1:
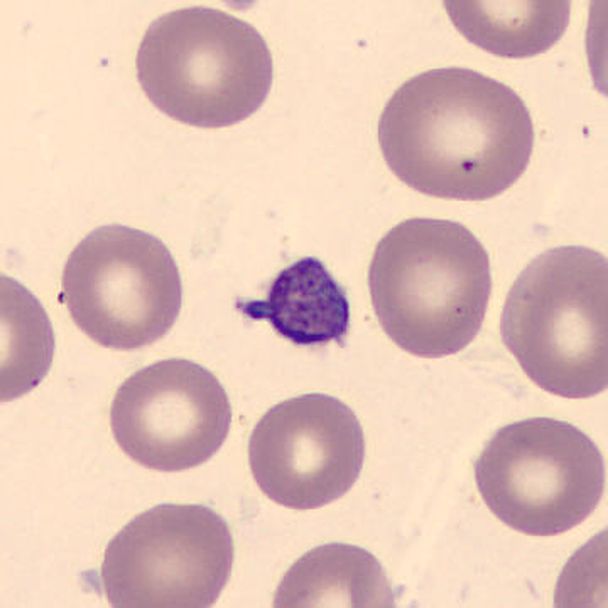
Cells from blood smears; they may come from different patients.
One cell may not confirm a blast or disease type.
Giant platelet.
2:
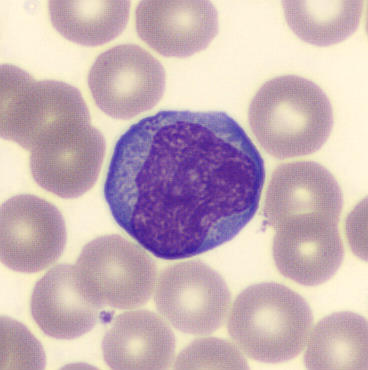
Hyperbasophilic/activated lymphocyte.
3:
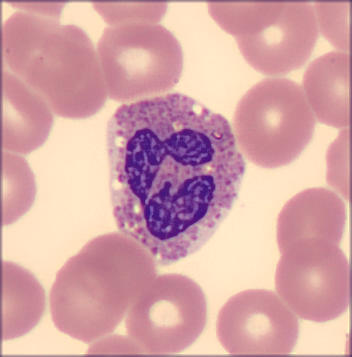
Eosinophil.
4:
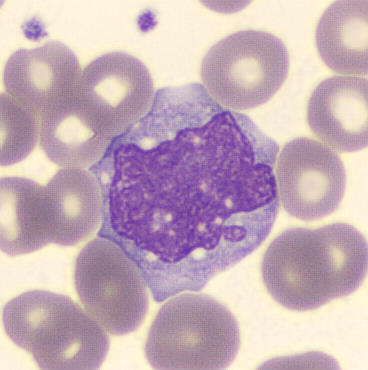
Monocyte.